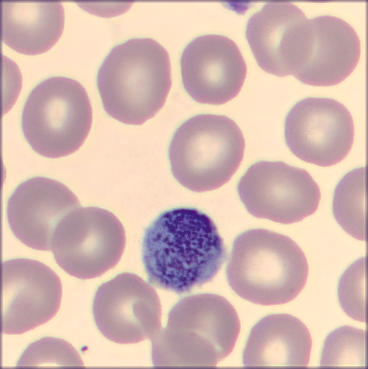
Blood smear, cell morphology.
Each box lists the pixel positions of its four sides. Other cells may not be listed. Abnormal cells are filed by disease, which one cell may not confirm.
Giant platelet: left=139, top=204, right=224, bottom=293